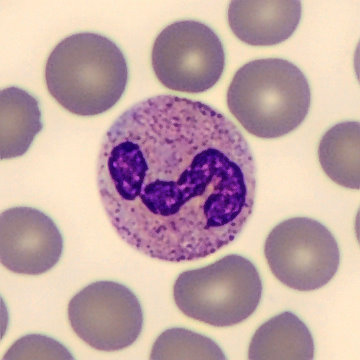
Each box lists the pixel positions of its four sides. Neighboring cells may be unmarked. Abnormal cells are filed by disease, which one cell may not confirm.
Stained blood film.
left=94, top=92, right=259, bottom=266: neutrophil